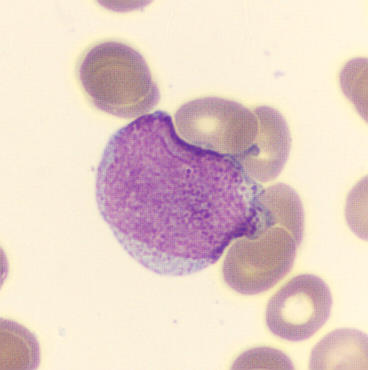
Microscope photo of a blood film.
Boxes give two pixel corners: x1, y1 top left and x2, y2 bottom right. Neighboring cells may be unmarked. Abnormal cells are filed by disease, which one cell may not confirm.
Acute promyelocytic leukemia (AML-M3) cell: x1=91 y1=105 x2=261 y2=281